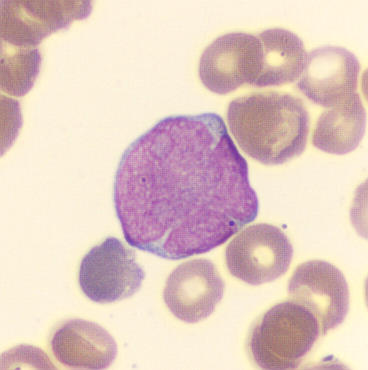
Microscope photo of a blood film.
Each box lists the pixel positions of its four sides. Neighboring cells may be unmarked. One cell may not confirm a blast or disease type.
left=110, top=110, right=259, bottom=262: acute promyelocytic leukemia (AML-M3) cell